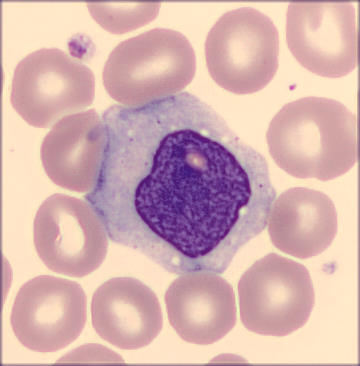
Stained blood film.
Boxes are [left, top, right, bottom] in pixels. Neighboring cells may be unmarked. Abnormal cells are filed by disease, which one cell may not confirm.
Monocyte: [84, 91, 272, 277]